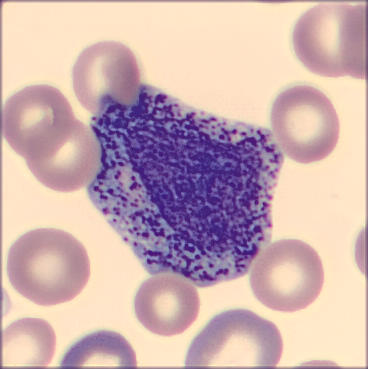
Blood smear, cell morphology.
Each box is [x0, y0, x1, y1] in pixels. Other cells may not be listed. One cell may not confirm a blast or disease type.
Promyelocyte: [83, 82, 279, 290]